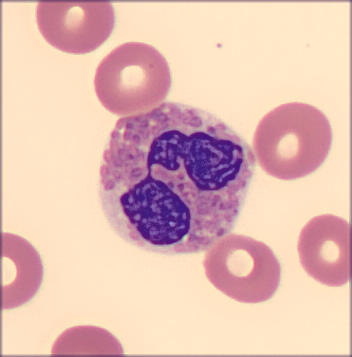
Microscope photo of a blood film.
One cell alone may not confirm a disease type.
Classified as an eosinophil.